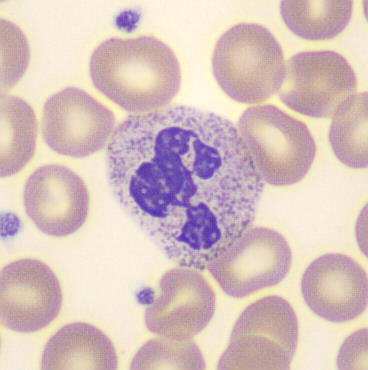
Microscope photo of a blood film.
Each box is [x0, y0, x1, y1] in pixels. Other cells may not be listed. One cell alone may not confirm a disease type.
Neutrophil: [103, 102, 264, 274]